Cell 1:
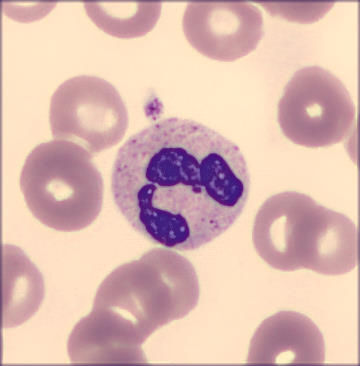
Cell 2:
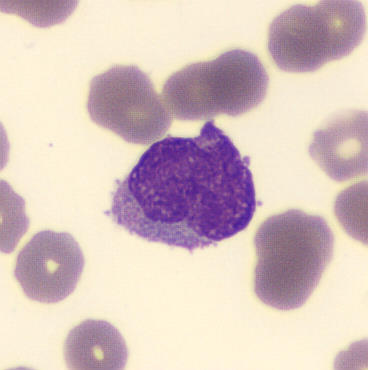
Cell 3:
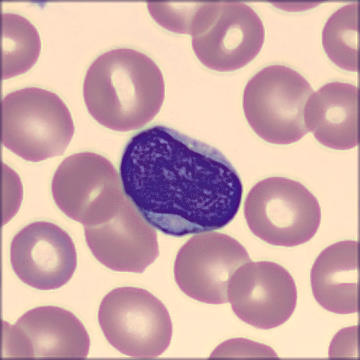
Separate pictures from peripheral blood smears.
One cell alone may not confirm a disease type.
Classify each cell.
Cell 1: neutrophil
Cell 2: acute promyelocytic leukemia (AML-M3) cell
Cell 3: chronic lymphocytic leukemia cell